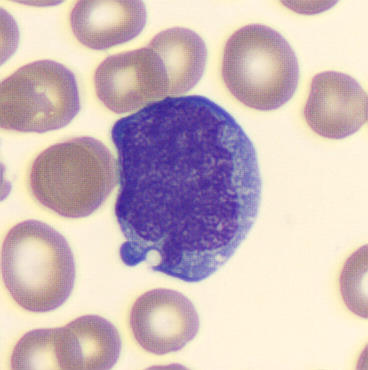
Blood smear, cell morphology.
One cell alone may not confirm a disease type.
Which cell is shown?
Mantle cell lymphoma cell.